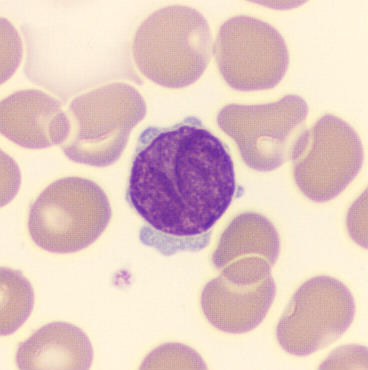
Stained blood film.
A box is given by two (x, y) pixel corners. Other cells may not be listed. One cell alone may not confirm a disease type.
Sézary cell: (125, 115)-(238, 255)